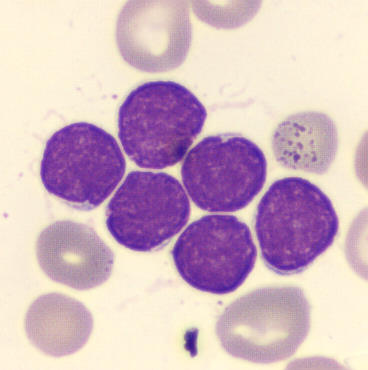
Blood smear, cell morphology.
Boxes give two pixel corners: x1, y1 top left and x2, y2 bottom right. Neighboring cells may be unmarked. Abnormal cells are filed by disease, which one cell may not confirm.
x1=38 y1=119 x2=124 y2=211: follicular lymphoma cell
x1=103 y1=169 x2=190 y2=252: follicular lymphoma cell
x1=116 y1=79 x2=205 y2=169: follicular lymphoma cell
x1=180 y1=130 x2=269 y2=213: follicular lymphoma cell
x1=254 y1=175 x2=339 y2=277: follicular lymphoma cell
5 cells are marked: follicular lymphoma cell (5).